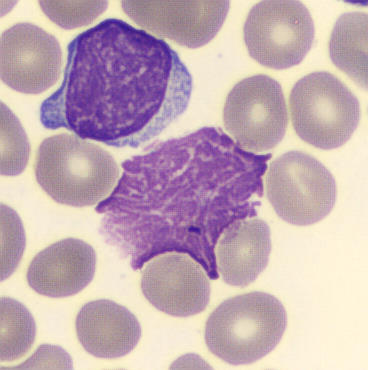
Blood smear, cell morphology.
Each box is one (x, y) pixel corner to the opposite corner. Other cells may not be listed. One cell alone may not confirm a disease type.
Chronic lymphocytic leukemia cell: (28, 14) to (178, 108)
Lysed cell: (95, 123) to (269, 278)